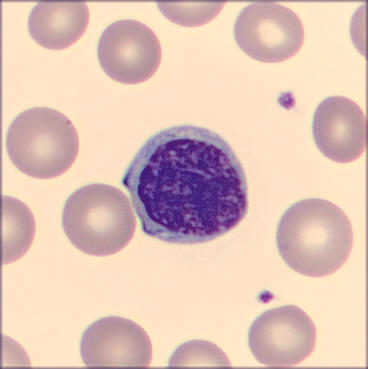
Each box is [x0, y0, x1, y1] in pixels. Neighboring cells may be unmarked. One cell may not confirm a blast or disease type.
Blood smear, cell morphology.
[121, 122, 249, 246]: chronic lymphocytic leukemia cell